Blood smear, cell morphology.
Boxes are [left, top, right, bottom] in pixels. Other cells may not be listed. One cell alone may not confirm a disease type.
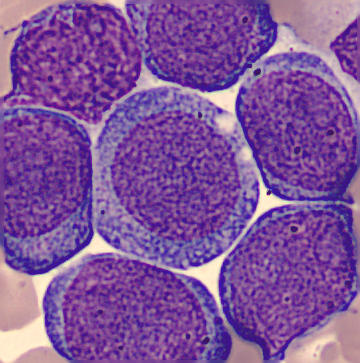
4 cells are marked: monoblast (4).
Monoblast: [44, 245, 217, 356]
Monoblast: [82, 82, 262, 257]
Monoblast: [212, 205, 349, 337]
Monoblast: [235, 46, 358, 205]